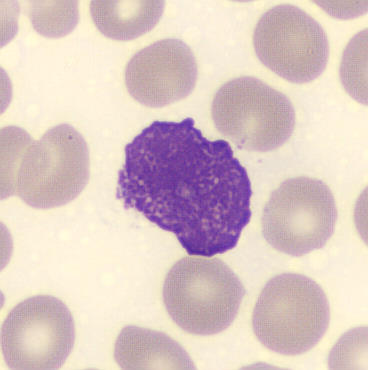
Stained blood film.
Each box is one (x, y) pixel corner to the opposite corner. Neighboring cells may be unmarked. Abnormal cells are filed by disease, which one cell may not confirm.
Lysed cell: (113, 116) to (254, 259)